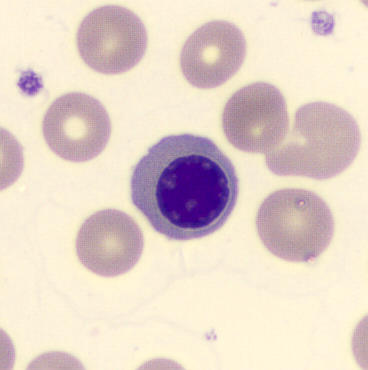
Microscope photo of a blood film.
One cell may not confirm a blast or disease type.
Erythroblast.